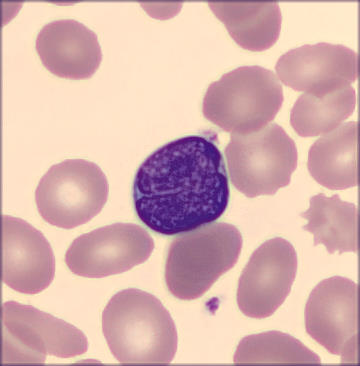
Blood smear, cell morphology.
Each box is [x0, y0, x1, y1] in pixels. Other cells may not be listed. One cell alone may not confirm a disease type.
Lymphoblast: [130, 130, 229, 237]